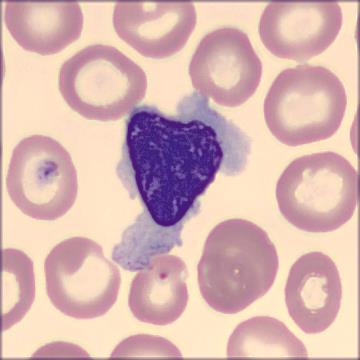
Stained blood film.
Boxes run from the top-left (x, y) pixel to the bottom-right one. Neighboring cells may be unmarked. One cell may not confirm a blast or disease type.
(112, 95) to (250, 273): large granular lymphocyte